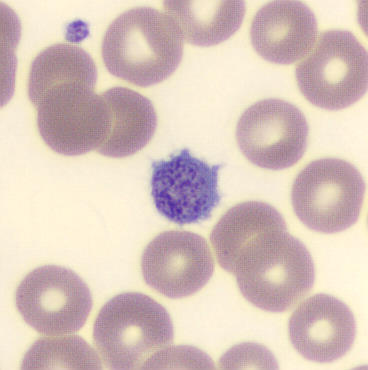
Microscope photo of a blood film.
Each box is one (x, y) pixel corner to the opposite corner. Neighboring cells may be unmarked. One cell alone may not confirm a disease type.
Giant platelet: (148, 148) to (222, 224)